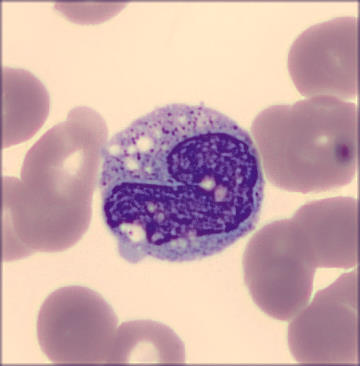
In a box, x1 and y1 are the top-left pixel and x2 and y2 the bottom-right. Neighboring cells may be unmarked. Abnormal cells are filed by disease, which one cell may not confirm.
Stained blood film.
x1=98 y1=100 x2=266 y2=265: monocyte